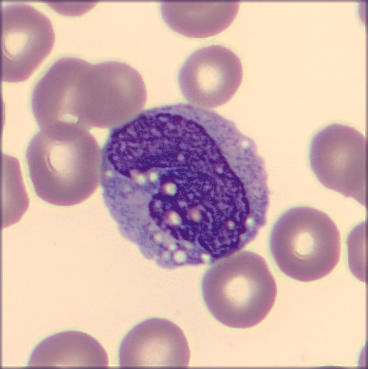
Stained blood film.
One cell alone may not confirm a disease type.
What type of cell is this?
The cell is a monocyte.